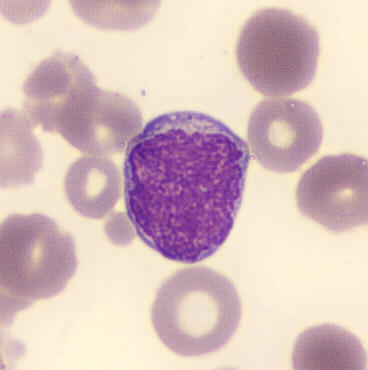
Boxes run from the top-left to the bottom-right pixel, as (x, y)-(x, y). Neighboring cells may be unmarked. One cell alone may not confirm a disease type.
Microscope photo of a blood film.
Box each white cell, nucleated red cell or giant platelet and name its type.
Myeloblast: (122, 108)-(252, 264)